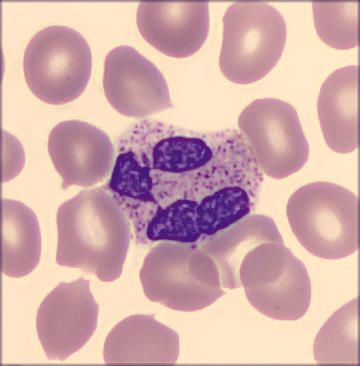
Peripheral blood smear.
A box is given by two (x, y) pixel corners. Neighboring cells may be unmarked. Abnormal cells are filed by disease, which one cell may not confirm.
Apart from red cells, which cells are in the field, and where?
Neutrophil: (106, 117)-(262, 251)